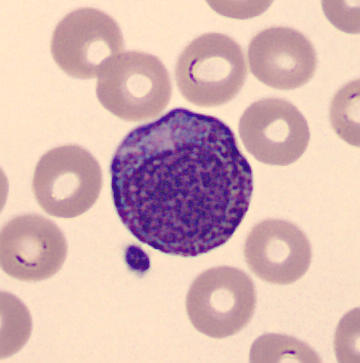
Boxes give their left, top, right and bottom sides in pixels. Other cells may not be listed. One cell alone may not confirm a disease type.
Microscope photo of a blood film.
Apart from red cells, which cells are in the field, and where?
Large granular lymphocyte: left=108, top=107, right=254, bottom=258